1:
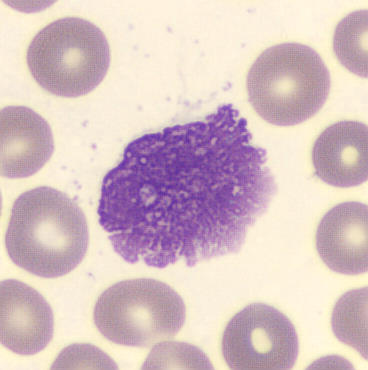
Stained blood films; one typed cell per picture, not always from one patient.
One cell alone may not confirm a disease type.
Lysed cell.
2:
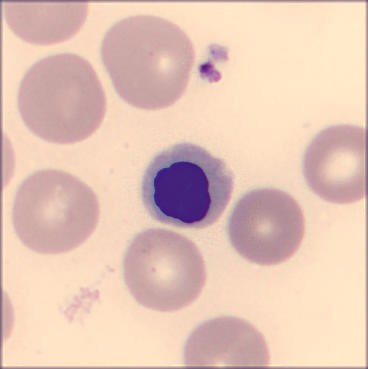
Erythroblast.
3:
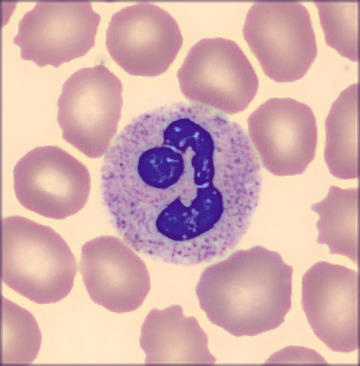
Neutrophil.
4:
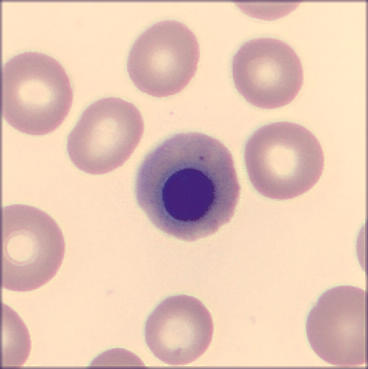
Erythroblast.